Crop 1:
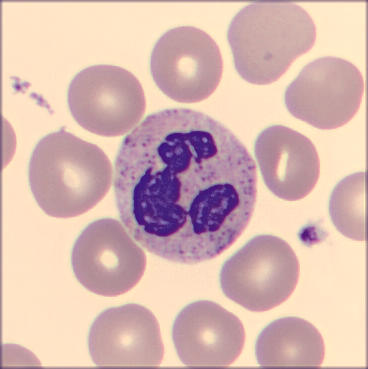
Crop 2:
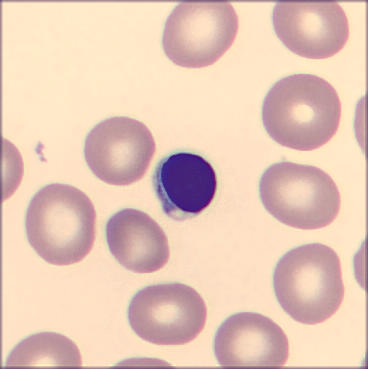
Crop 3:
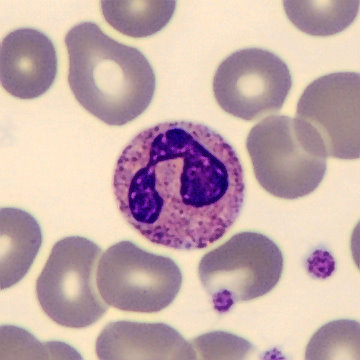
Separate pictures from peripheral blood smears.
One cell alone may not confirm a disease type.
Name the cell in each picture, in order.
Crop 1: neutrophil
Crop 2: erythroblast
Crop 3: neutrophil